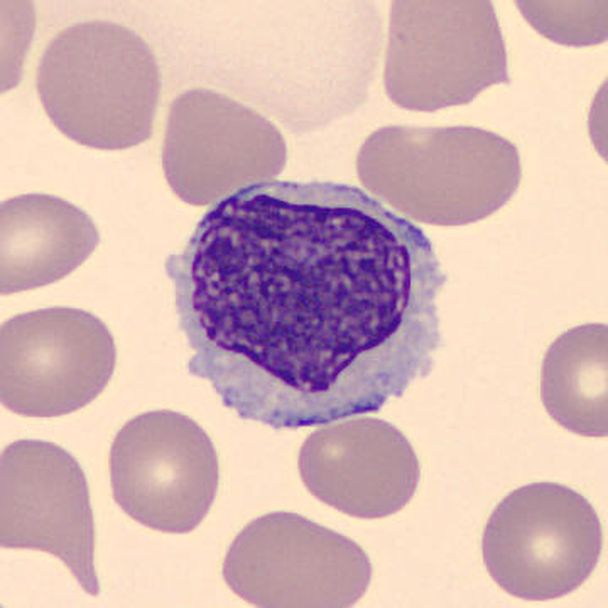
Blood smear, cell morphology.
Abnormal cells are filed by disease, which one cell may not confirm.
Marginal zone lymphoma cell.